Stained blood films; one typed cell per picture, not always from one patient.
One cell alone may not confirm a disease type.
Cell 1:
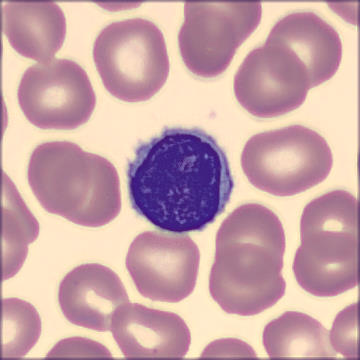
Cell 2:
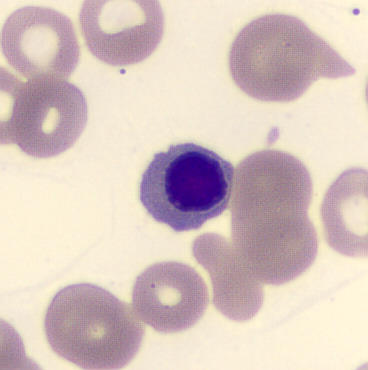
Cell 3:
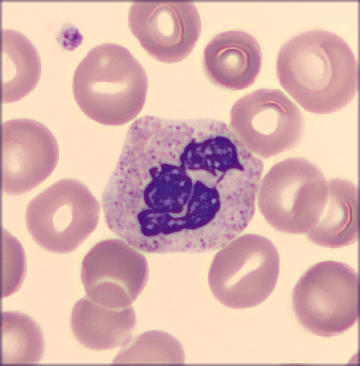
Cell 1: chronic lymphocytic leukemia cell
Cell 2: erythroblast
Cell 3: neutrophil